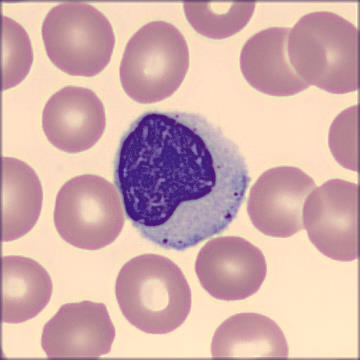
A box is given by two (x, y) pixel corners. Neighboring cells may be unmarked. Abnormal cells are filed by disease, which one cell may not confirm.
Blood smear, cell morphology.
Large granular lymphocyte: (112, 109)-(249, 253)